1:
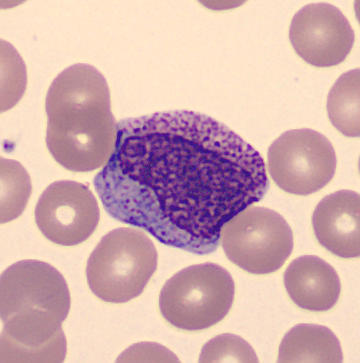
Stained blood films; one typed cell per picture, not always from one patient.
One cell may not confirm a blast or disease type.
Myelocyte.
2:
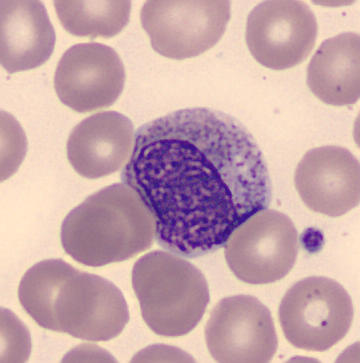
Myelocyte.
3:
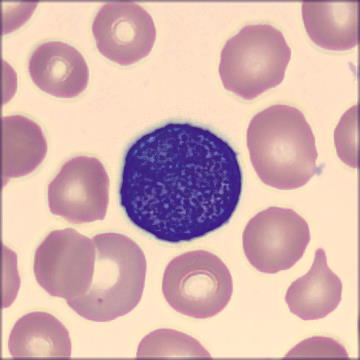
Lymphoblast.
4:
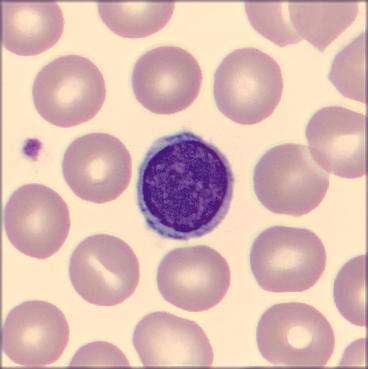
Chronic lymphocytic leukemia cell.
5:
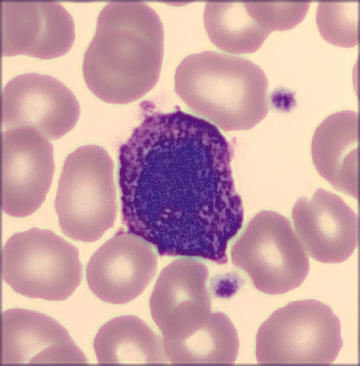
Basophil.
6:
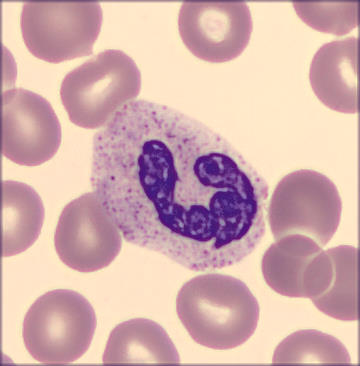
Neutrophil.